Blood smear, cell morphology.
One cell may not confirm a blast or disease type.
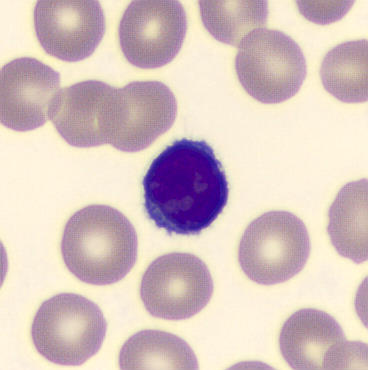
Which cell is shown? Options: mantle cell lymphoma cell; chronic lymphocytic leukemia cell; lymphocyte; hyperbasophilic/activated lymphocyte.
Lymphocyte.